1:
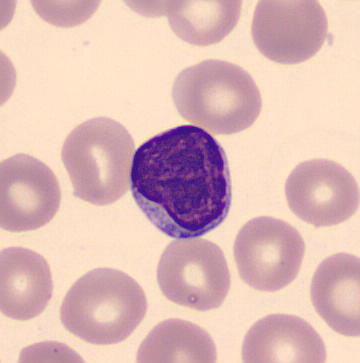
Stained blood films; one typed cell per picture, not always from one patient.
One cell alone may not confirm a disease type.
Chronic lymphocytic leukemia cell.
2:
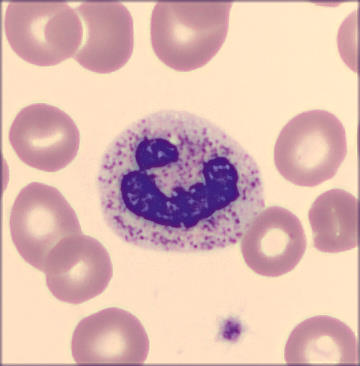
Neutrophil.